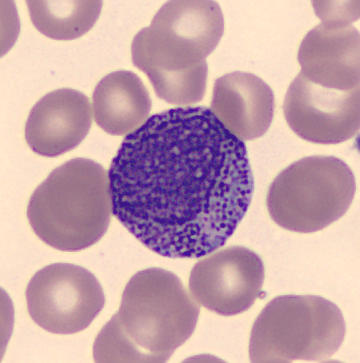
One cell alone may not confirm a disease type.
Peripheral blood smear.
Promyelocyte.